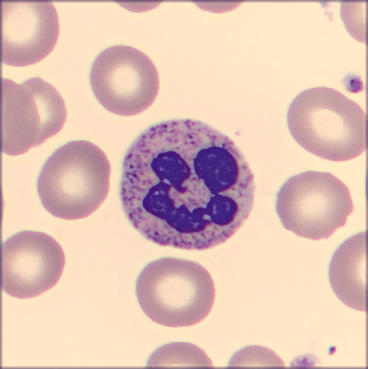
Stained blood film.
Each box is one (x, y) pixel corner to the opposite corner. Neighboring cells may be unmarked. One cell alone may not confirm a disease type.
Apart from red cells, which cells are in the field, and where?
Neutrophil: (117, 116) to (257, 253)